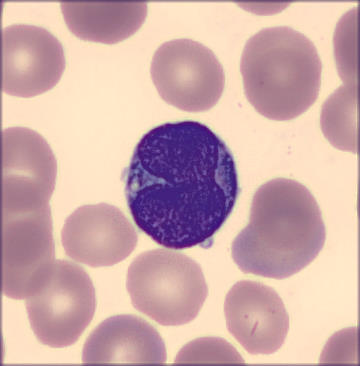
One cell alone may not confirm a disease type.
Peripheral blood smear.
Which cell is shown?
Acute promyelocytic leukemia (AML-M3) cell.